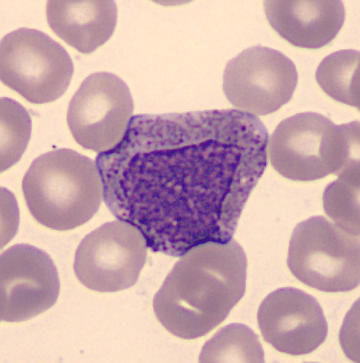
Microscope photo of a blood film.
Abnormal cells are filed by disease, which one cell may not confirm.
Cell type: myelocyte.